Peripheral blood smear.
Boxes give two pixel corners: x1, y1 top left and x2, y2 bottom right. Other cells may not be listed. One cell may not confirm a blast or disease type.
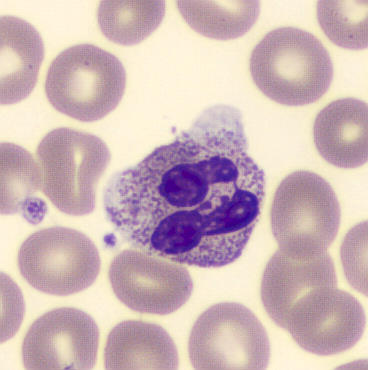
Neutrophil: x1=102 y1=110 x2=268 y2=271